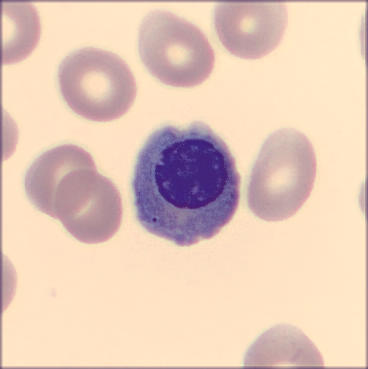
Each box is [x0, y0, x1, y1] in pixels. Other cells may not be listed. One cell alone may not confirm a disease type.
Stained blood film.
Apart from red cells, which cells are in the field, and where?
Erythroblast: [131, 120, 240, 246]